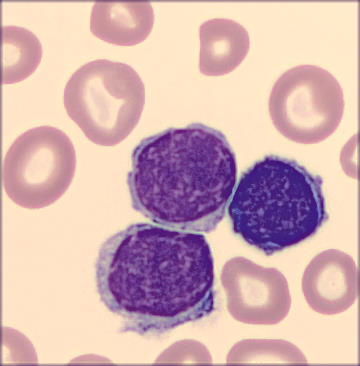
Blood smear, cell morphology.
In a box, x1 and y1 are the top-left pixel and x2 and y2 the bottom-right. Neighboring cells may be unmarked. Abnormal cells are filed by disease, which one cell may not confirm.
3 cells are marked: chronic lymphocytic leukemia cell (3).
Chronic lymphocytic leukemia cell: x1=93 y1=221 x2=217 y2=338
Chronic lymphocytic leukemia cell: x1=126 y1=122 x2=239 y2=235
Chronic lymphocytic leukemia cell: x1=229 y1=153 x2=326 y2=255